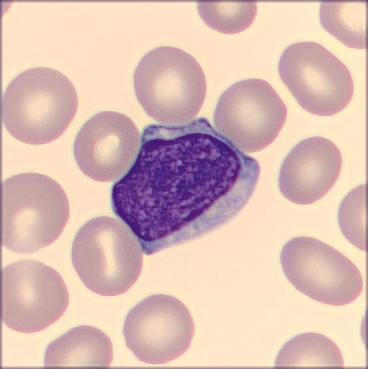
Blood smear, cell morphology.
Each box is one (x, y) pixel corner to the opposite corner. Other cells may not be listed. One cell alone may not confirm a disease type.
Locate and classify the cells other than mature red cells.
Chronic lymphocytic leukemia cell: (109, 116) to (260, 256)